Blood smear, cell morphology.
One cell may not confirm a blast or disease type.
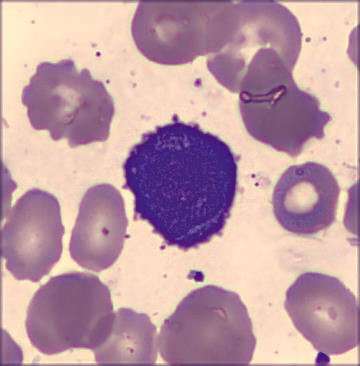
The cell is an acute promyelocytic leukemia (AML-M3) cell.